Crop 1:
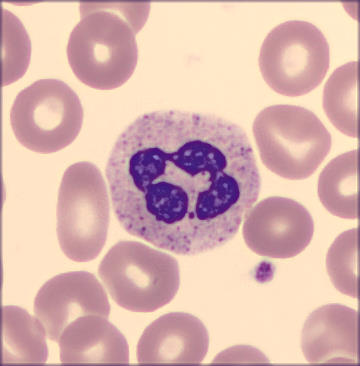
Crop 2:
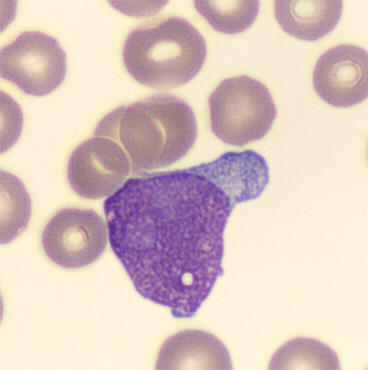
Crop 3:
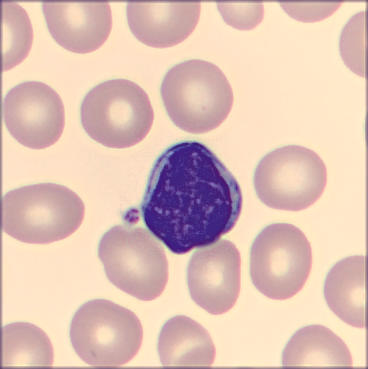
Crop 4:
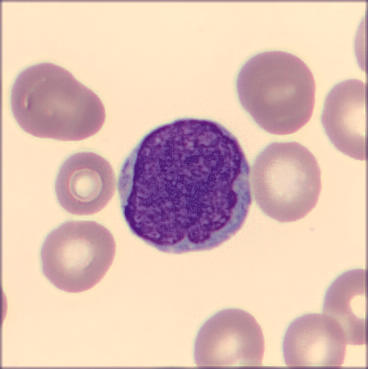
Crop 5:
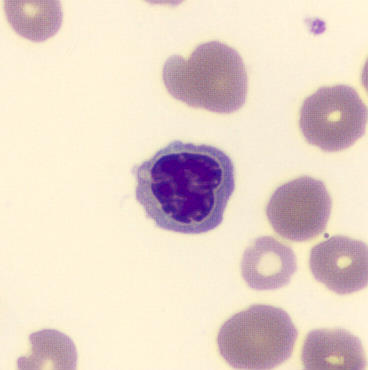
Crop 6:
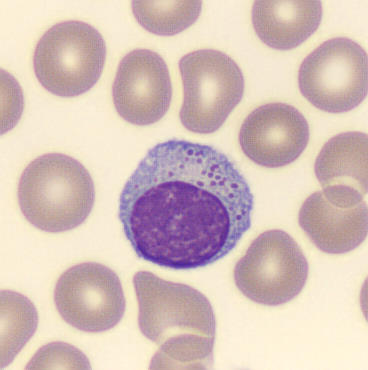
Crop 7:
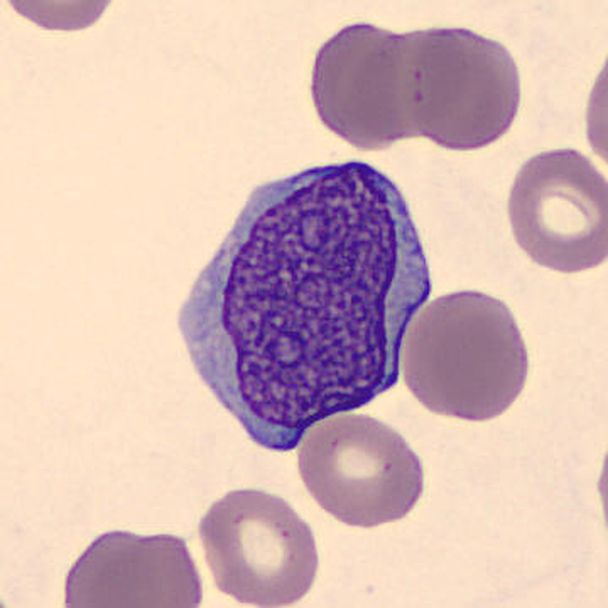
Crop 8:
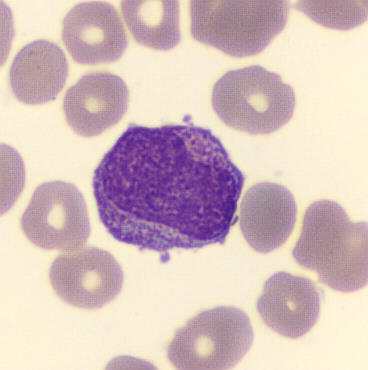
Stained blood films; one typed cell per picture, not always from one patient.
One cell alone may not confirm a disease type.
Crop 1: neutrophil
Crop 2: undifferentiated blast
Crop 3: chronic lymphocytic leukemia cell
Crop 4: lymphoblast
Crop 5: erythroblast
Crop 6: large granular lymphocyte
Crop 7: myeloblast
Crop 8: acute promyelocytic leukemia (AML-M3) cell